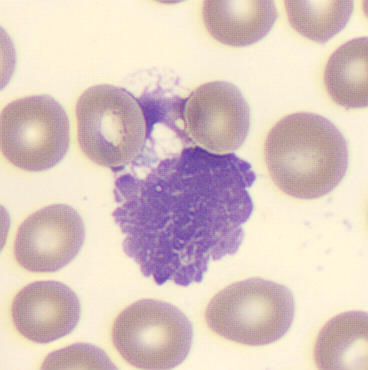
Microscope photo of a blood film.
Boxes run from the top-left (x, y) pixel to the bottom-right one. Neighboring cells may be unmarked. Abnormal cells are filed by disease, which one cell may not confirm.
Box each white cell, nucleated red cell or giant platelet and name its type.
Lysed cell: (107, 151) to (255, 356)